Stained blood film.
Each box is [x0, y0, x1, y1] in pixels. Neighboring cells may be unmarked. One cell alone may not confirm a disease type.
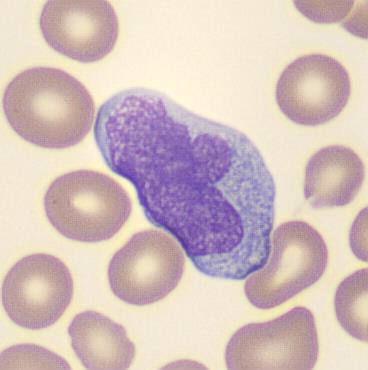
Monocyte: [95, 88, 275, 285]